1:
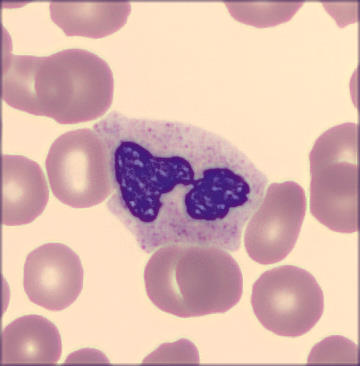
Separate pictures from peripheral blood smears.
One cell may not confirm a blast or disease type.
Neutrophil.
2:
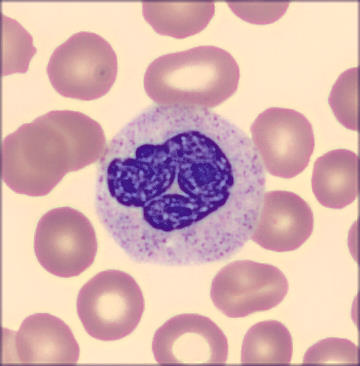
Neutrophil.
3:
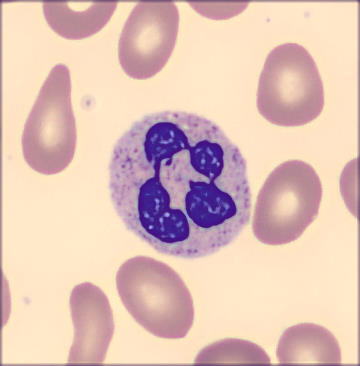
Neutrophil.